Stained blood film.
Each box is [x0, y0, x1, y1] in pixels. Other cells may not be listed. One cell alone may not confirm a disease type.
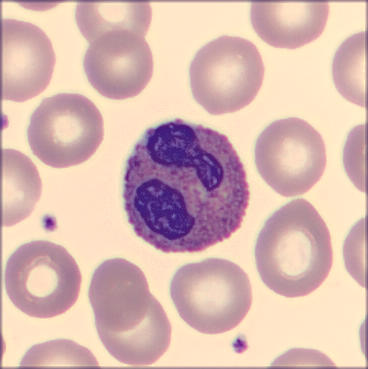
Eosinophil: [119, 117, 251, 256]